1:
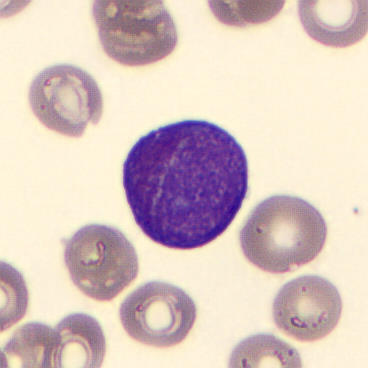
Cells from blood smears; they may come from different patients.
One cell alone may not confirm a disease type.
Acute promyelocytic leukemia (AML-M3) cell.
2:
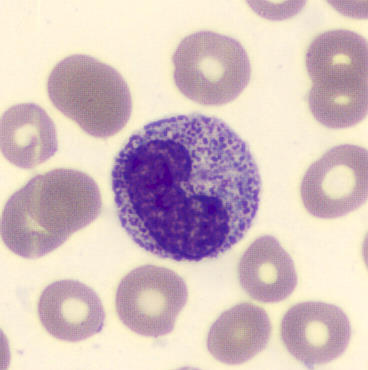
Metamyelocyte.